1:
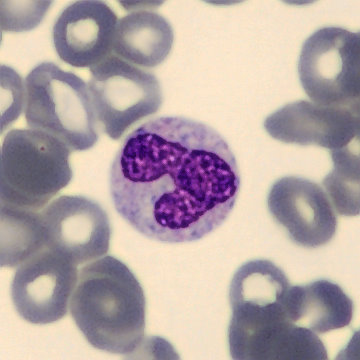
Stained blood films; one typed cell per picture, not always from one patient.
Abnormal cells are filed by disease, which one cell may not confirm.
Neutrophil.
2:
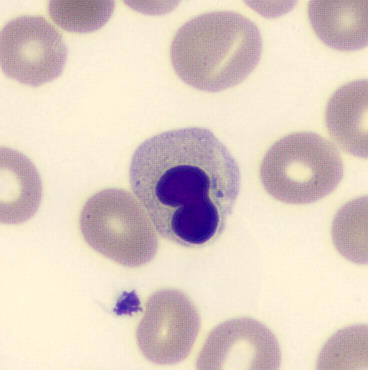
Erythroblast.